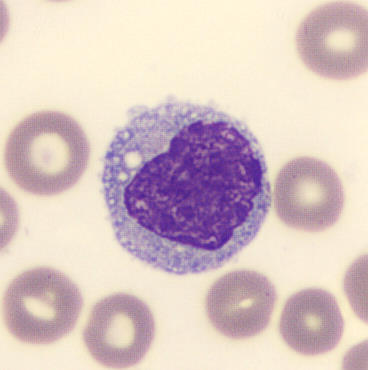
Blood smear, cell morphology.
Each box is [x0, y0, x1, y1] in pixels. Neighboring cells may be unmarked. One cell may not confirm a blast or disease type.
[96, 97, 274, 278]: monocyte